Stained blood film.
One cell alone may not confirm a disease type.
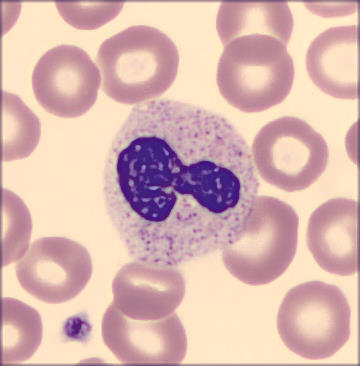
The cell is a neutrophil.